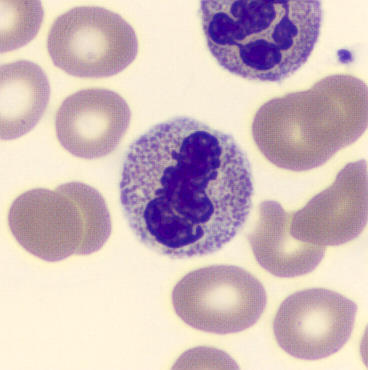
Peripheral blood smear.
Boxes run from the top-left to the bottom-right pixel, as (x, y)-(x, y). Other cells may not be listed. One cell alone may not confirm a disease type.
(116, 113)-(256, 262): neutrophil